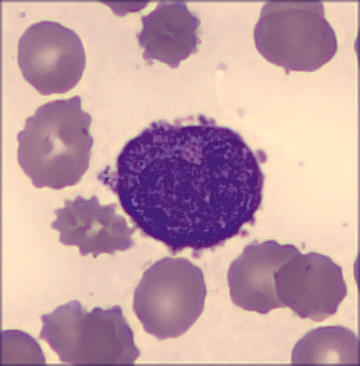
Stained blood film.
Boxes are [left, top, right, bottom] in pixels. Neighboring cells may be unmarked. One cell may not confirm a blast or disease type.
Acute promyelocytic leukemia (AML-M3) cell: [112, 111, 266, 255]